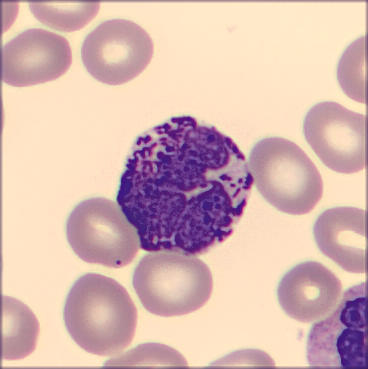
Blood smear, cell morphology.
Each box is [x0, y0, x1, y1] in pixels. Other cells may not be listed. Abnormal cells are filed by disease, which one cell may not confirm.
Basophil: [112, 114, 254, 261]